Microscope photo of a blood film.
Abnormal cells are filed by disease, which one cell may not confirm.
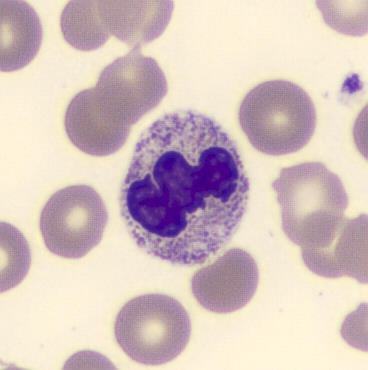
Classified as a neutrophil.